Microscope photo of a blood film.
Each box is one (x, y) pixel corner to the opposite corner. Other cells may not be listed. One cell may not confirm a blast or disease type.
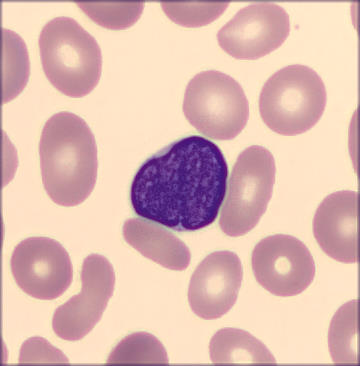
(128, 134) to (229, 232): lymphoblast